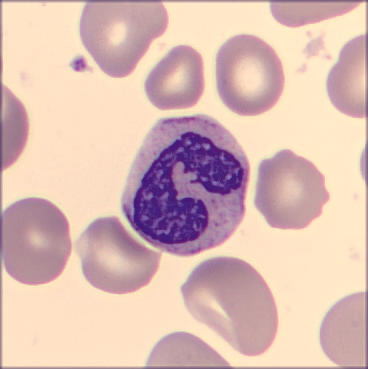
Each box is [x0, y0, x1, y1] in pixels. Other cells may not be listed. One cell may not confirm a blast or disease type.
Microscope photo of a blood film.
Neutrophil: [120, 114, 252, 259]